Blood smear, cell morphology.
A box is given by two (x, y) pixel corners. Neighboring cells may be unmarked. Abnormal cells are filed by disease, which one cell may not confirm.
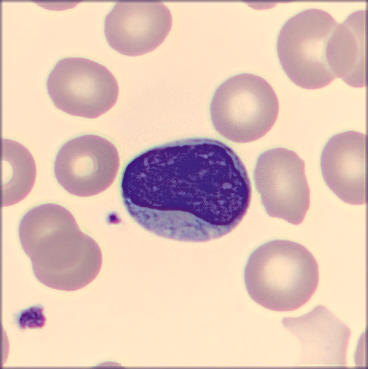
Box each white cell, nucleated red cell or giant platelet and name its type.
Chronic lymphocytic leukemia cell: (119, 134)-(253, 245)